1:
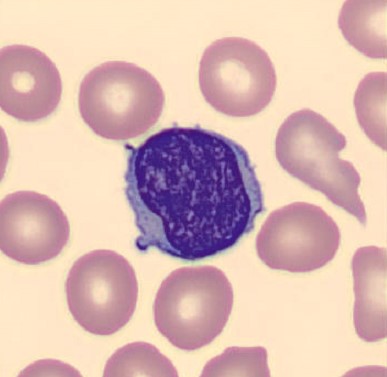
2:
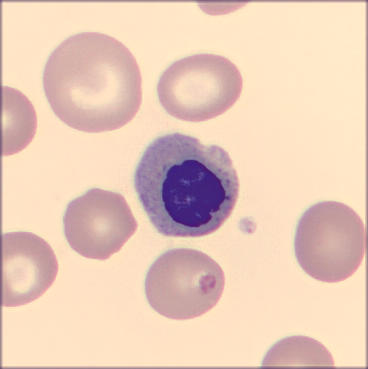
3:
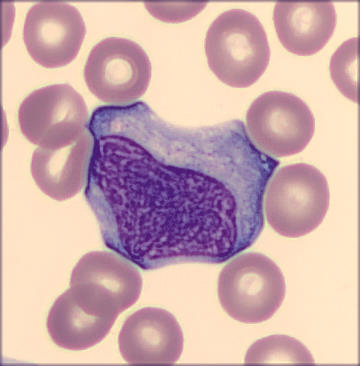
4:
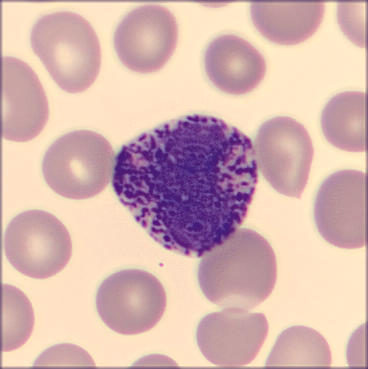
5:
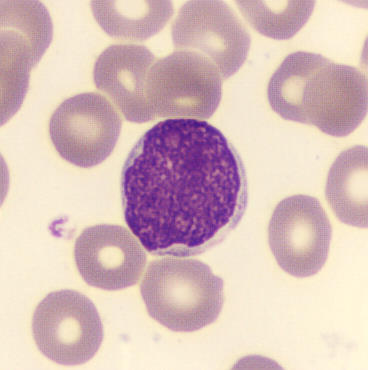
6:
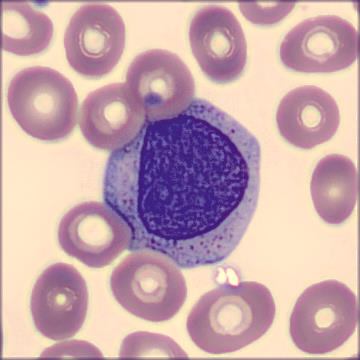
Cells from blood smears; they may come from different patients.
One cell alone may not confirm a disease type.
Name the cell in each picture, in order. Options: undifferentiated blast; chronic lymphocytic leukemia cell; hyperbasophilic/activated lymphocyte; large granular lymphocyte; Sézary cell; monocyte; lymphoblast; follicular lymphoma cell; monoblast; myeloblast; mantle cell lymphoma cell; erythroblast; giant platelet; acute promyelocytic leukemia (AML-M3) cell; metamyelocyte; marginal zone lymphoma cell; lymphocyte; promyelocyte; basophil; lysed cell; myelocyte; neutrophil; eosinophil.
1: mantle cell lymphoma cell
2: erythroblast
3: hyperbasophilic/activated lymphocyte
4: basophil
5: myeloblast
6: acute promyelocytic leukemia (AML-M3) cell